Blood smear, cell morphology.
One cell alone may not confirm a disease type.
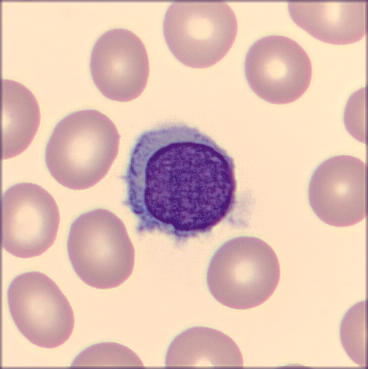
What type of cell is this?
Lymphocyte.